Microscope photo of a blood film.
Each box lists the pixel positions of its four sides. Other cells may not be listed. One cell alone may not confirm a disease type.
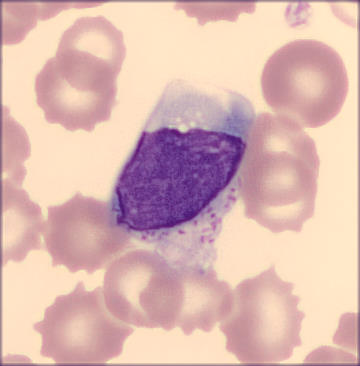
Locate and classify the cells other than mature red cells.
Large granular lymphocyte: left=109, top=82, right=254, bottom=271